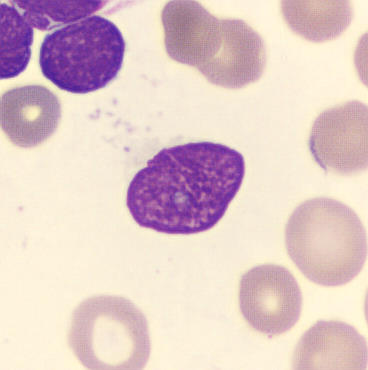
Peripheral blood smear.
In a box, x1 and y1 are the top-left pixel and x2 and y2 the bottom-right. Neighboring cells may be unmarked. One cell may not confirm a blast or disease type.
x1=33 y1=7 x2=135 y2=94: chronic lymphocytic leukemia cell
x1=125 y1=136 x2=247 y2=240: lysed cell